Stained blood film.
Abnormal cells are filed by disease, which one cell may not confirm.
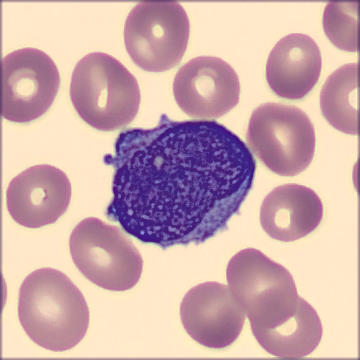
Cell type: acute promyelocytic leukemia (AML-M3) cell.